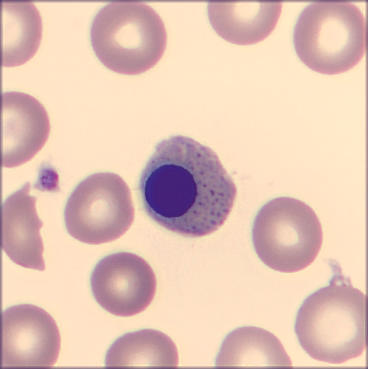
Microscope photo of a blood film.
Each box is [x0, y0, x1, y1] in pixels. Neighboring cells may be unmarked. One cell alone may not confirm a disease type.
Erythroblast: [138, 135, 235, 239]